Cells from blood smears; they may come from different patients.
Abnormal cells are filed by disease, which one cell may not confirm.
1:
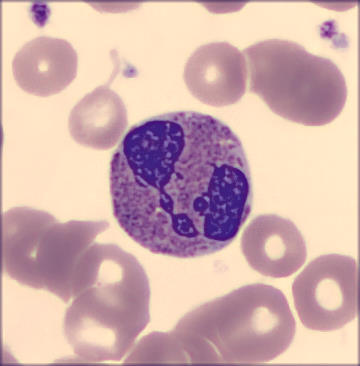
Eosinophil.
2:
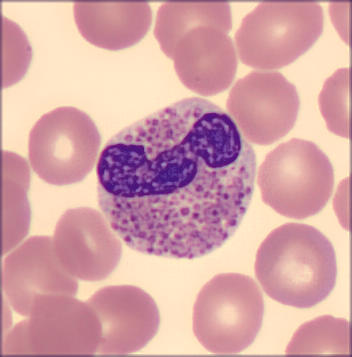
Eosinophil.